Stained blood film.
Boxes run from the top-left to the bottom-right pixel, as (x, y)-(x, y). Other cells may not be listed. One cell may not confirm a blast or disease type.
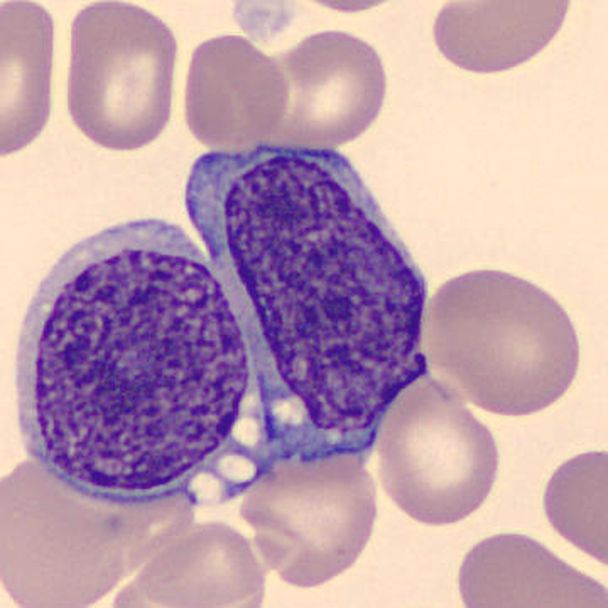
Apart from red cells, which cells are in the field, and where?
Monoblast: (14, 218)-(254, 512)
Monoblast: (219, 108)-(407, 468)